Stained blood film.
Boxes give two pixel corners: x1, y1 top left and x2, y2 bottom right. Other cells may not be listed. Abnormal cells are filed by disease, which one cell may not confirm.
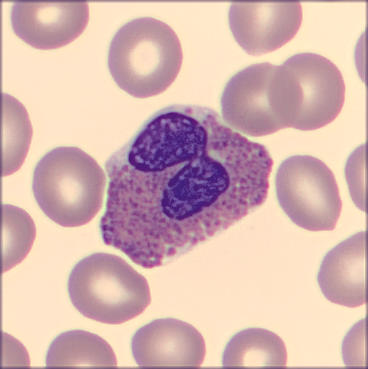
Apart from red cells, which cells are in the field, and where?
Eosinophil: x1=98 y1=102 x2=273 y2=270